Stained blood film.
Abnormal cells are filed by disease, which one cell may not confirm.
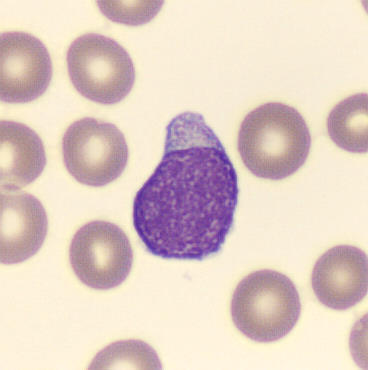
Classified as an undifferentiated blast.